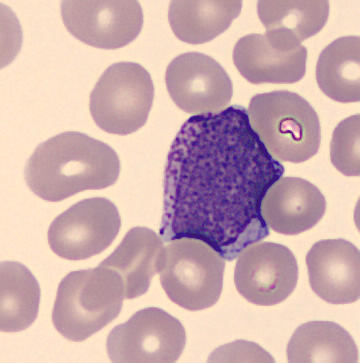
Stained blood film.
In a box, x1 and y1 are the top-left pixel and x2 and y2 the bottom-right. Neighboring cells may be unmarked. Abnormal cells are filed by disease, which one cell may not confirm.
Myelocyte: x1=158 y1=105 x2=283 y2=262